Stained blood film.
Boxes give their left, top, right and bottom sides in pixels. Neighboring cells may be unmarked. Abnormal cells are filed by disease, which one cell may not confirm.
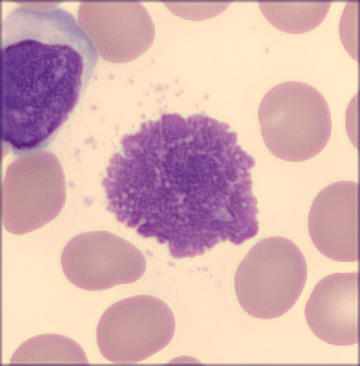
Lysed cell: left=101, top=111, right=258, bottom=259